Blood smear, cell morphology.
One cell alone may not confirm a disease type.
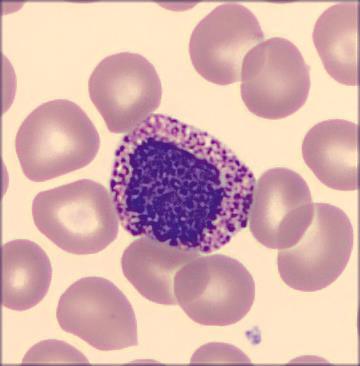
Basophil.